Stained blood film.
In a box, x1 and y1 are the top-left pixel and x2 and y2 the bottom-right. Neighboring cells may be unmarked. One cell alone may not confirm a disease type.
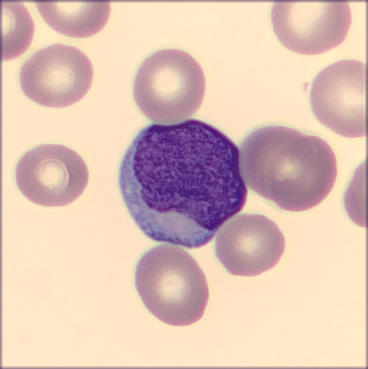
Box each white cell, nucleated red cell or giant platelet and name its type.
Undifferentiated blast: x1=115 y1=116 x2=247 y2=248